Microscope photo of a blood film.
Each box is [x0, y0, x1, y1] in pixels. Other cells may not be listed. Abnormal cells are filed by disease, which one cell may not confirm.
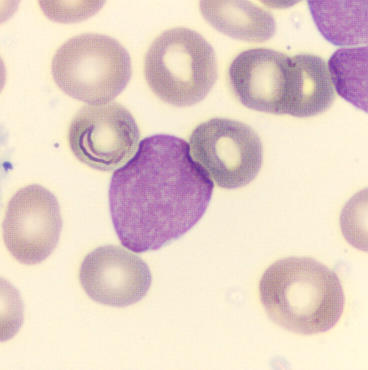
[106, 132, 214, 255]: lymphoblast